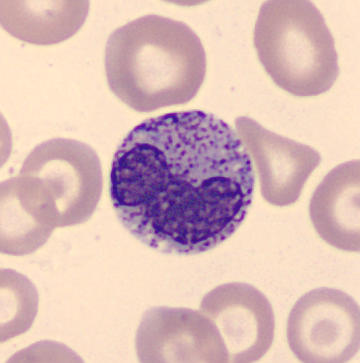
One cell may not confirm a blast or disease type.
Stained blood film.
The cell is a metamyelocyte.